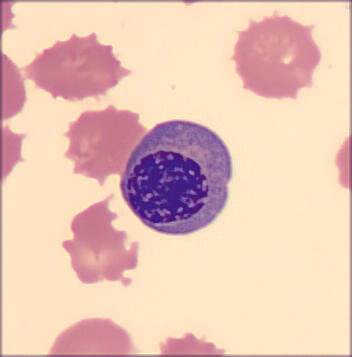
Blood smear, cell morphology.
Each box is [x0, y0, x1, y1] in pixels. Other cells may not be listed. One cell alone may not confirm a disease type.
Erythroblast: [121, 117, 233, 236]